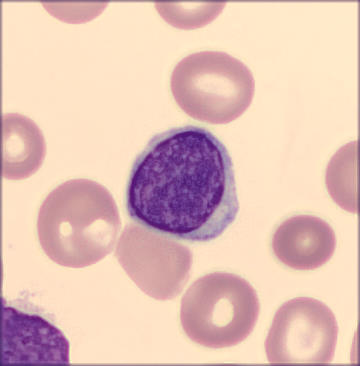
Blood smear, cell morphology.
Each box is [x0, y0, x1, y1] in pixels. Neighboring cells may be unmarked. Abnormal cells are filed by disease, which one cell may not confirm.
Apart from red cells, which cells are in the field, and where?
Chronic lymphocytic leukemia cell: [1, 295, 72, 365]
Chronic lymphocytic leukemia cell: [124, 124, 239, 242]